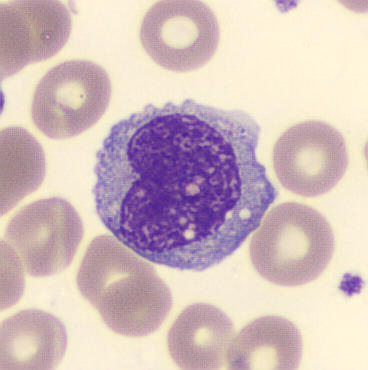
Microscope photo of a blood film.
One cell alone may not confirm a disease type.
Classified as a monocyte.